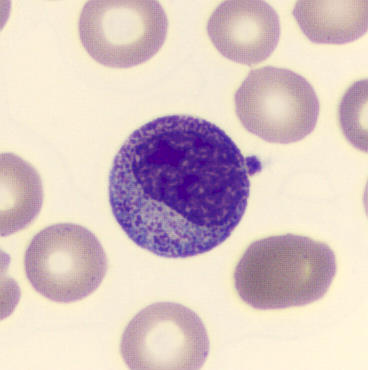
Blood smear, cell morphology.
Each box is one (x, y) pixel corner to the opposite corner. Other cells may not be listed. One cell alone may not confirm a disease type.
Myelocyte: (102, 112) to (252, 262)